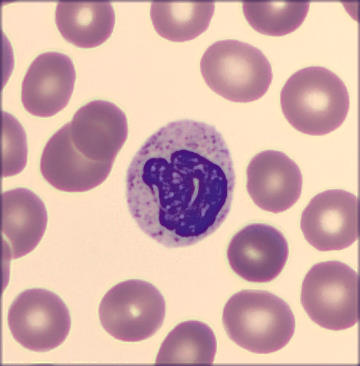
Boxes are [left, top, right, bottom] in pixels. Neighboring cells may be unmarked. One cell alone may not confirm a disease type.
Stained blood film.
[125, 118, 236, 249]: neutrophil